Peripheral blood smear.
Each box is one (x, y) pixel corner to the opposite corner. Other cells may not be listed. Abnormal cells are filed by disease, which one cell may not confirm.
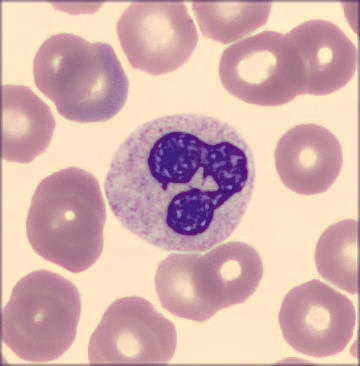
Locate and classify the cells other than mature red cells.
Neutrophil: (104, 109) to (255, 255)